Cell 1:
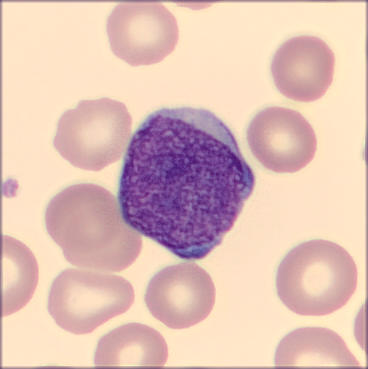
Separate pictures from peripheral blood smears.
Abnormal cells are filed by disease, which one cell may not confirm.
Undifferentiated blast.
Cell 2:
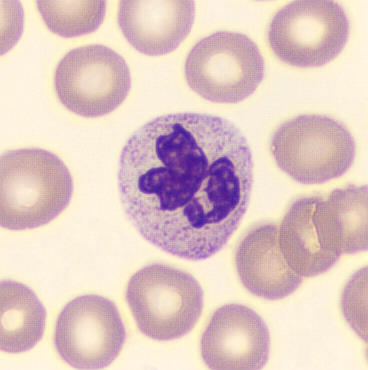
Neutrophil.
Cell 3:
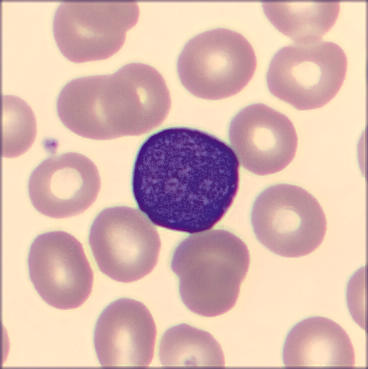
Lymphoblast.
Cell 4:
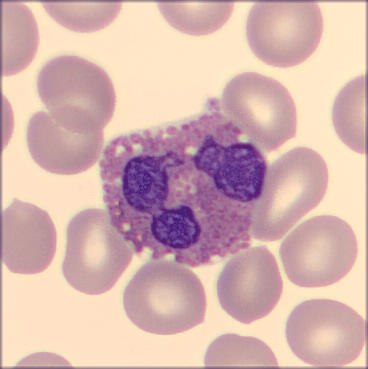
Eosinophil.